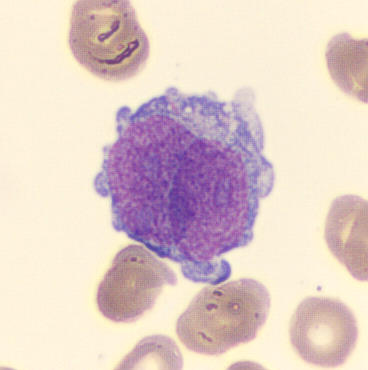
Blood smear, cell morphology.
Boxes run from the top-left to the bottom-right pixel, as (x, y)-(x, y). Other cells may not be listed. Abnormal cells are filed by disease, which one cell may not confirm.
(91, 84)-(273, 282): acute promyelocytic leukemia (AML-M3) cell